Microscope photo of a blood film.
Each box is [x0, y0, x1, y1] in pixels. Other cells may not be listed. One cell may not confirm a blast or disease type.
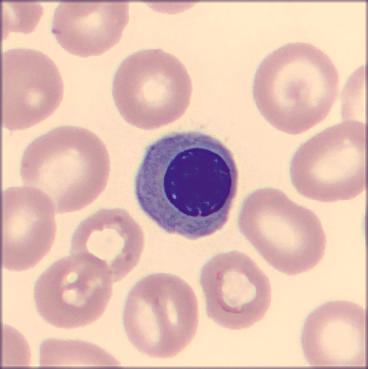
Erythroblast: [133, 128, 238, 238]